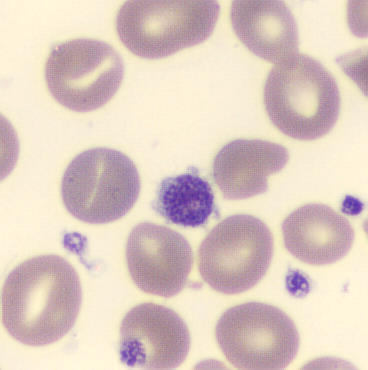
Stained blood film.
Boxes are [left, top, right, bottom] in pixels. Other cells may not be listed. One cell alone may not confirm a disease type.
[141, 152, 226, 229]: giant platelet